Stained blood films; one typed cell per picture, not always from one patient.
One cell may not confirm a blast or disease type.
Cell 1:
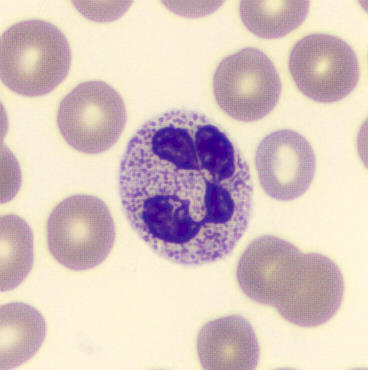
Neutrophil.
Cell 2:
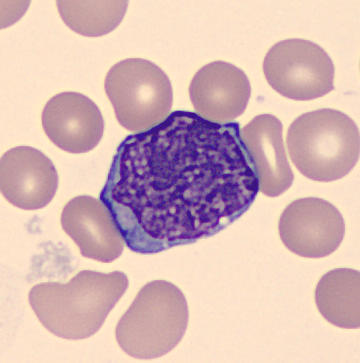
Lymphoblast.